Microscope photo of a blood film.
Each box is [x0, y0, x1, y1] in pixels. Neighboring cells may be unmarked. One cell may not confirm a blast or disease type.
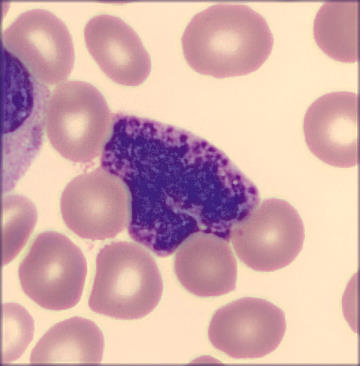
Basophil: [97, 114, 257, 258]